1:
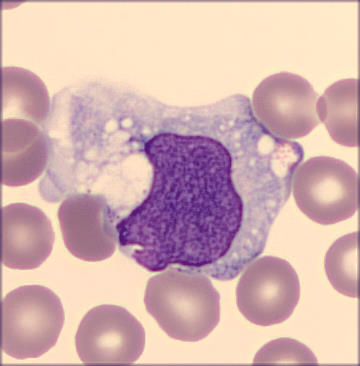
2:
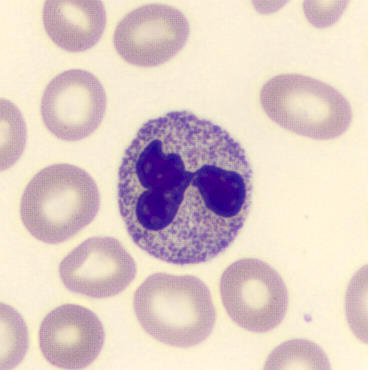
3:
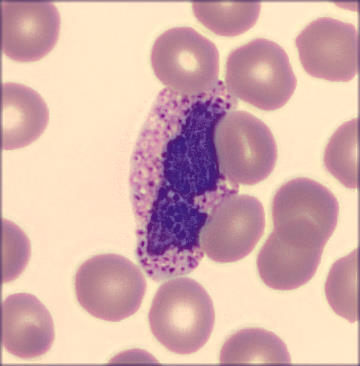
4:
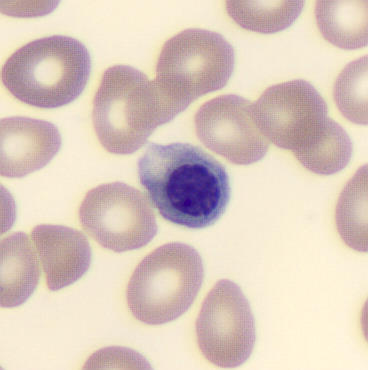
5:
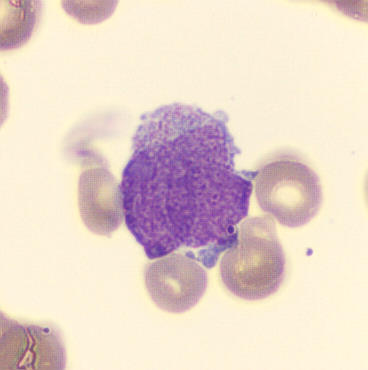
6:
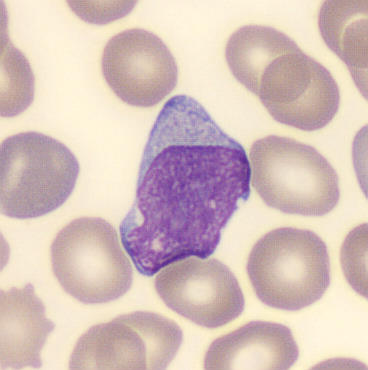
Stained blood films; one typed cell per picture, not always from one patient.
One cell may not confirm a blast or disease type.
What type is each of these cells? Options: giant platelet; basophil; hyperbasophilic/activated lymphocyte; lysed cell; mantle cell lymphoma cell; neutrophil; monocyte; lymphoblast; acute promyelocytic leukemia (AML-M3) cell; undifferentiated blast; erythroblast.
1: monocyte
2: neutrophil
3: basophil
4: erythroblast
5: acute promyelocytic leukemia (AML-M3) cell
6: undifferentiated blast